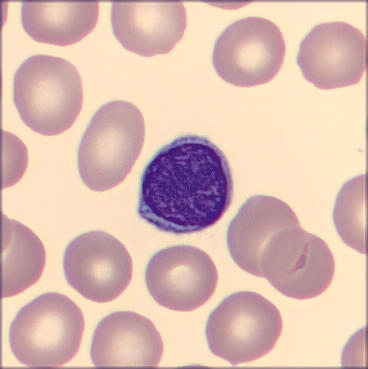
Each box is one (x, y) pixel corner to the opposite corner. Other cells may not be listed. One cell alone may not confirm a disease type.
Stained blood film.
Lymphocyte: (135, 133) to (233, 236)